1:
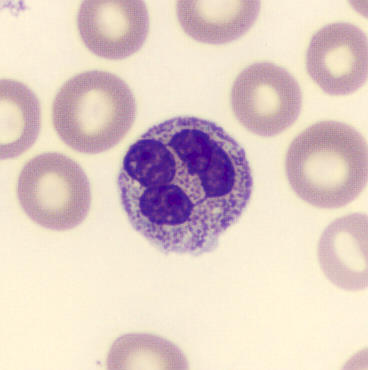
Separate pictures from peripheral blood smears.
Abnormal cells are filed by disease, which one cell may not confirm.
Neutrophil.
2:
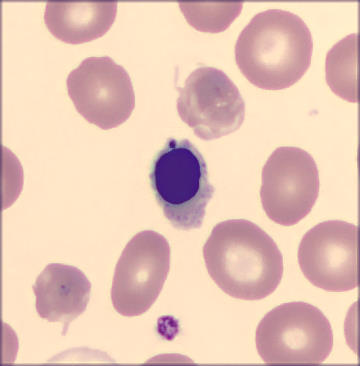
Erythroblast.